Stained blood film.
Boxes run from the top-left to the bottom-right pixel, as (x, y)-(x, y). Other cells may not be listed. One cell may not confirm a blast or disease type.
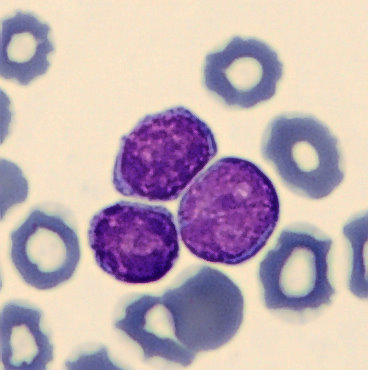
Chronic lymphocytic leukemia cell: (86, 198)-(180, 285)
Chronic lymphocytic leukemia cell: (110, 103)-(218, 203)
Chronic lymphocytic leukemia cell: (178, 156)-(279, 265)
3 cells are marked: chronic lymphocytic leukemia cell (3).